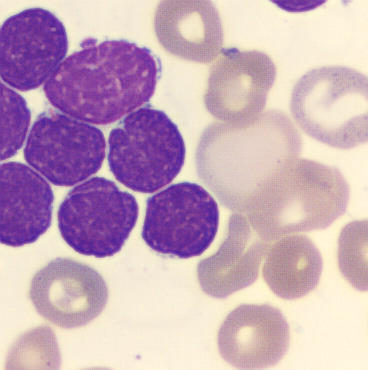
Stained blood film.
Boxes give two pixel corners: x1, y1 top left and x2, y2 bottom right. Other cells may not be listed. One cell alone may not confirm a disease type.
4 cells are marked: follicular lymphoma cell (3) and lysed cell (1).
x1=28 y1=109 x2=91 y2=172: follicular lymphoma cell
x1=50 y1=41 x2=159 y2=118: lysed cell
x1=96 y1=84 x2=203 y2=186: follicular lymphoma cell
x1=141 y1=182 x2=220 y2=258: follicular lymphoma cell